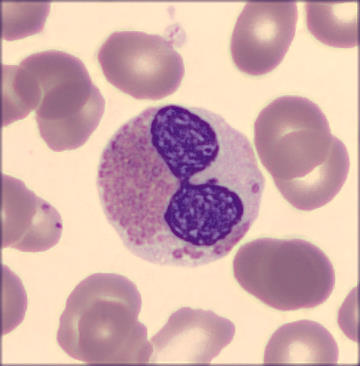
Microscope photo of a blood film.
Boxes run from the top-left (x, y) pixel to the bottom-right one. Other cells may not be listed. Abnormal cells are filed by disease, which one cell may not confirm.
Eosinophil: (93, 102) to (263, 268)